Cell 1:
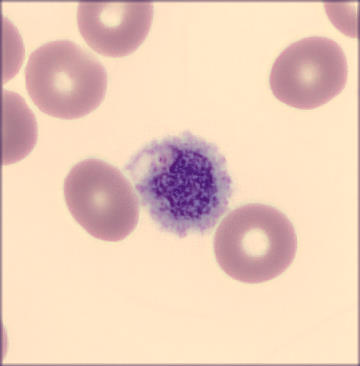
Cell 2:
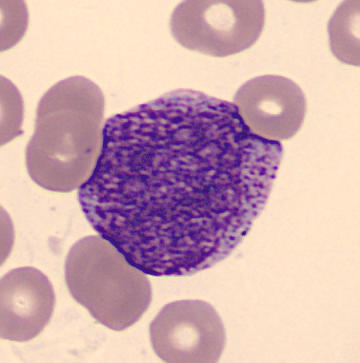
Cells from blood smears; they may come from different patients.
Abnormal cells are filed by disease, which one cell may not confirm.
Cell 1: giant platelet
Cell 2: promyelocyte